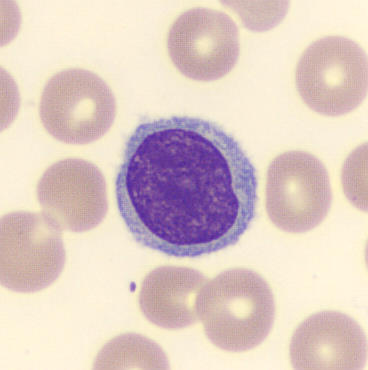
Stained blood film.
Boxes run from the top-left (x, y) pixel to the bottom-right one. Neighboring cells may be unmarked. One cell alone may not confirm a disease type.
(113, 112) to (261, 261): marginal zone lymphoma cell